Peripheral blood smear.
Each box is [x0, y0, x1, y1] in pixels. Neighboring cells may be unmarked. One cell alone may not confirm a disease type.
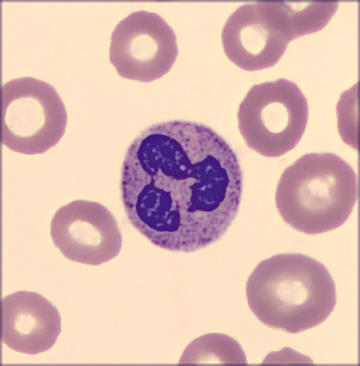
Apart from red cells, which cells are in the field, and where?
Neutrophil: [118, 117, 244, 254]